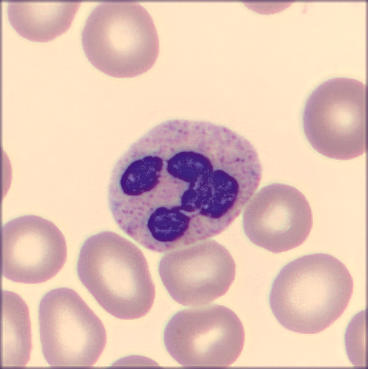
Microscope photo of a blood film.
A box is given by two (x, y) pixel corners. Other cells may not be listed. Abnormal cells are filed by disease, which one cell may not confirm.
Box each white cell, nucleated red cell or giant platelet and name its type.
Neutrophil: (105, 116)-(259, 255)